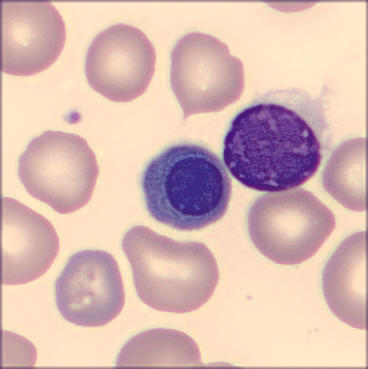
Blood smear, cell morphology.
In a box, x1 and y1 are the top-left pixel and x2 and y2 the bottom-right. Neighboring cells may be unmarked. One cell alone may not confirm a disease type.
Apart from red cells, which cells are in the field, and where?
Erythroblast: x1=138 y1=139 x2=232 y2=231
Lymphocyte: x1=212 y1=87 x2=335 y2=200